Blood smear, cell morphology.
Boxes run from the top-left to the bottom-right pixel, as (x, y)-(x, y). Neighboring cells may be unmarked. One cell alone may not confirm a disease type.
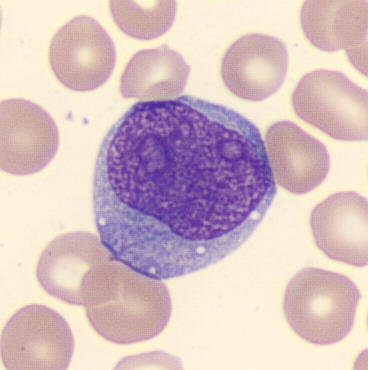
Monoblast: (88, 92)-(275, 283)